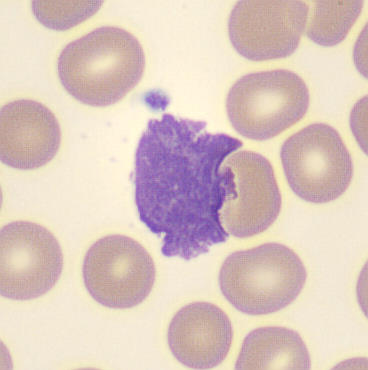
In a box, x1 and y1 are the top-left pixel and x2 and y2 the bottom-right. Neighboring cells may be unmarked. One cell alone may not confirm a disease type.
Blood smear, cell morphology.
x1=128 y1=105 x2=242 y2=260: lysed cell